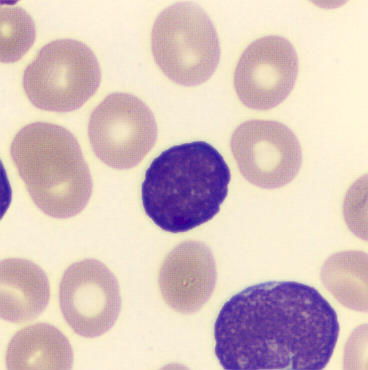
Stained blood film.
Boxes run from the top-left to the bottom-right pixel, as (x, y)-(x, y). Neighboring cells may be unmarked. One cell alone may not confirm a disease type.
Lymphocyte: (140, 136)-(232, 234)
Mantle cell lymphoma cell: (204, 270)-(327, 370)